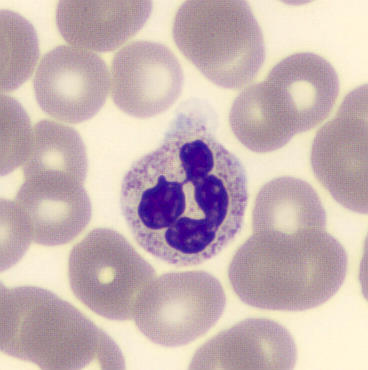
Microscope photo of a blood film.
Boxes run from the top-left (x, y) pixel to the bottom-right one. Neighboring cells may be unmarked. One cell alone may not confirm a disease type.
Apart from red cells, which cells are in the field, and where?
Neutrophil: (119, 111) to (251, 268)